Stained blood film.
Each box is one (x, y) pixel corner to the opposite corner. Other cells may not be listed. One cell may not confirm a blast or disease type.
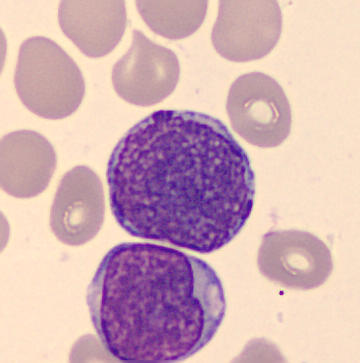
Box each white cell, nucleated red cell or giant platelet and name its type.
Lymphoblast: (78, 253) to (222, 340)
Lymphoblast: (103, 104) to (256, 255)